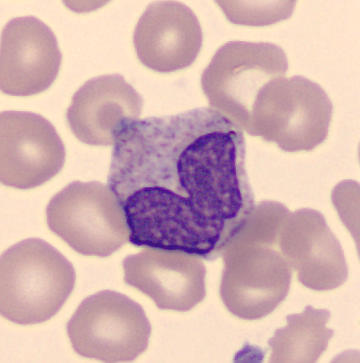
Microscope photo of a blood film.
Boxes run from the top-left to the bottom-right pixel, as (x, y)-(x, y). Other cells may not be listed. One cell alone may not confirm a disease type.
Metamyelocyte: (104, 107)-(252, 259)